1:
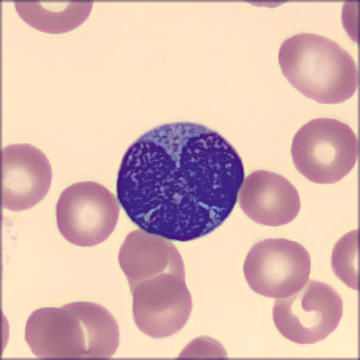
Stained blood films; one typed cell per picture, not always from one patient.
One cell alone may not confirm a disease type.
Acute promyelocytic leukemia (AML-M3) cell.
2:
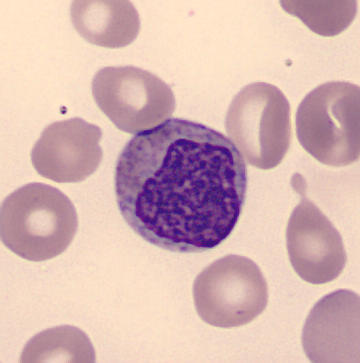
Myelocyte.
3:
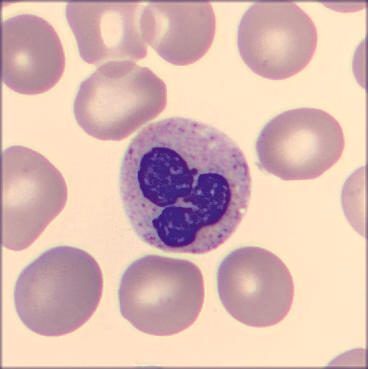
Neutrophil.
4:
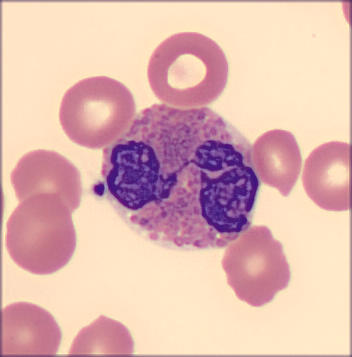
Eosinophil.
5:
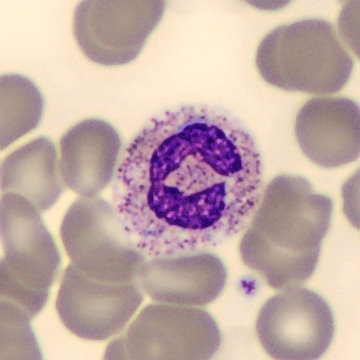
Neutrophil.
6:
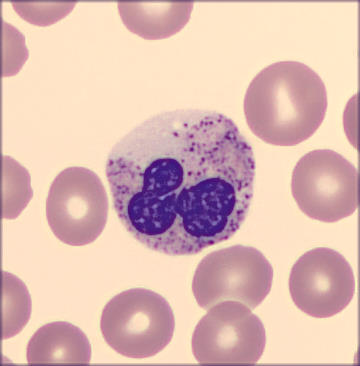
Neutrophil.